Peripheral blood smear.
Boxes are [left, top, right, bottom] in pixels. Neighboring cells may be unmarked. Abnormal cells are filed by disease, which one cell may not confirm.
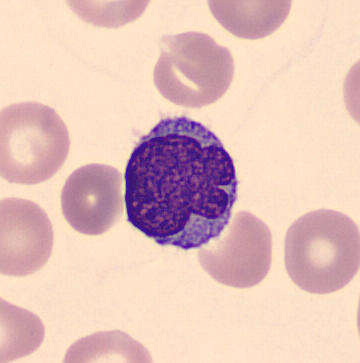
[122, 115, 239, 251]: marginal zone lymphoma cell